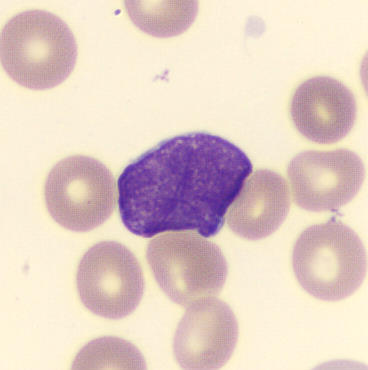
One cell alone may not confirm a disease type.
Stained blood film.
Classified as a mantle cell lymphoma cell.